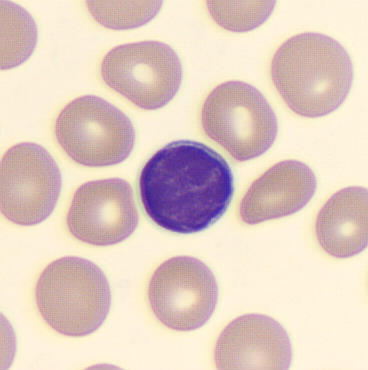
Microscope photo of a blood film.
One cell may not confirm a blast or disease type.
This is a chronic lymphocytic leukemia cell.